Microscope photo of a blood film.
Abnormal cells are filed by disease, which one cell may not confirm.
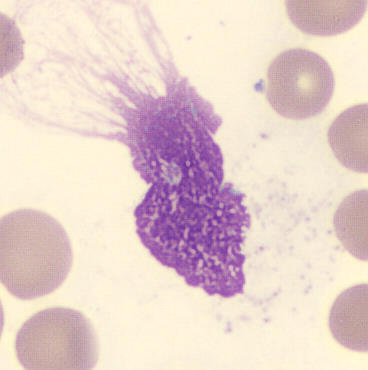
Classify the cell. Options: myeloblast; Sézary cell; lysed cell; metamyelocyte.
The cell is a lysed cell.